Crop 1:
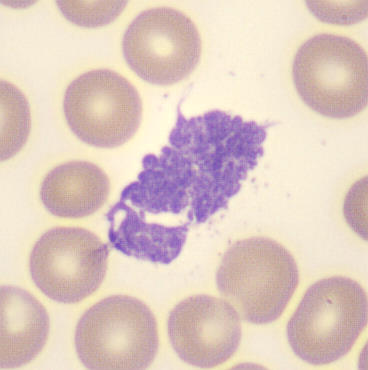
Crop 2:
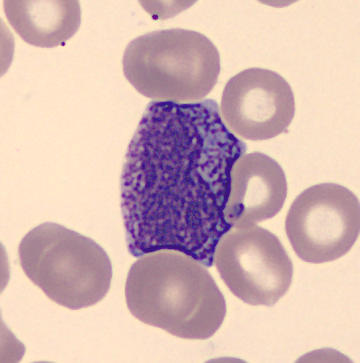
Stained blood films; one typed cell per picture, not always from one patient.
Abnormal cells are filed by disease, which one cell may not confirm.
Crop 1: lysed cell
Crop 2: promyelocyte